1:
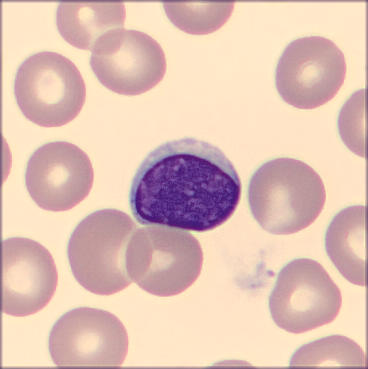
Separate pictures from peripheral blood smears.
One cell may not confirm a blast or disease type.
Chronic lymphocytic leukemia cell.
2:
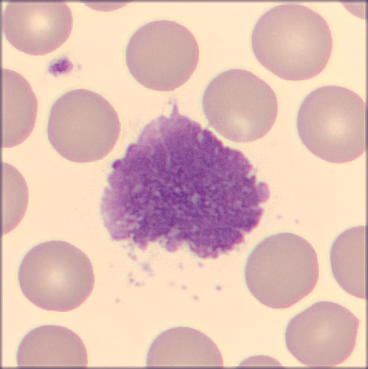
Lysed cell.